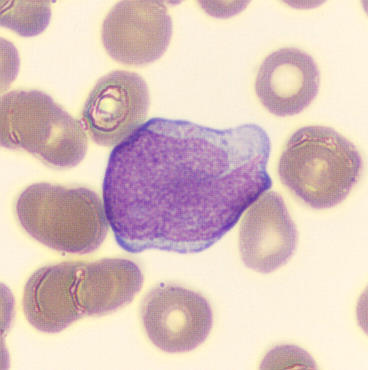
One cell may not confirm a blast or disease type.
Microscope photo of a blood film.
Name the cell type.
Acute promyelocytic leukemia (AML-M3) cell.